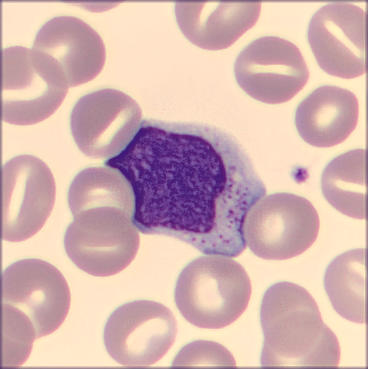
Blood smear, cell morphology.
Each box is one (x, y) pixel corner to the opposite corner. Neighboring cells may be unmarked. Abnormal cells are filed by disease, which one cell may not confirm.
(105, 118) to (264, 259): large granular lymphocyte